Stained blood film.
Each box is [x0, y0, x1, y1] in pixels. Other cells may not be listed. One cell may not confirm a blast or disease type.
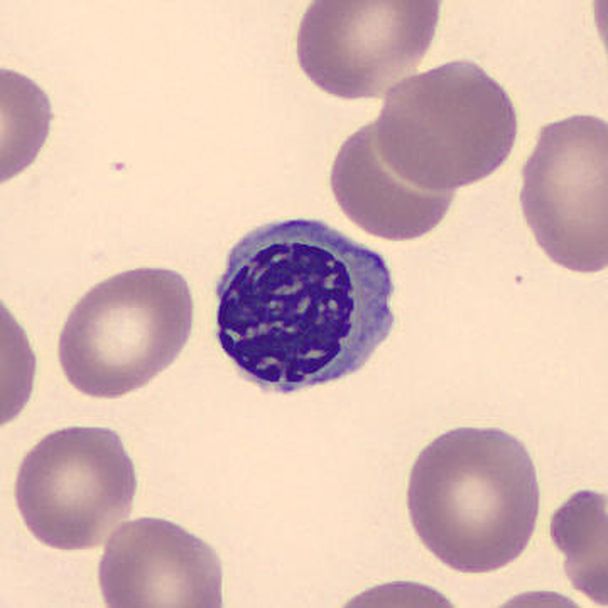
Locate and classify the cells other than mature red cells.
Erythroblast: [212, 215, 396, 396]